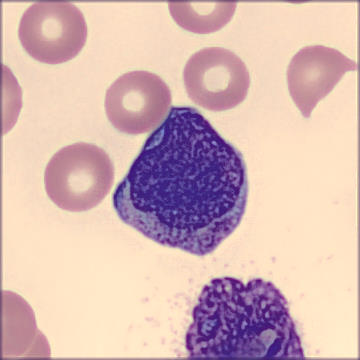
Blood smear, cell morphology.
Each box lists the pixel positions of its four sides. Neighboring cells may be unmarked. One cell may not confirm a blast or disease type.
left=112, top=105, right=251, bottom=257: acute promyelocytic leukemia (AML-M3) cell
left=170, top=266, right=288, bottom=360: lysed cell